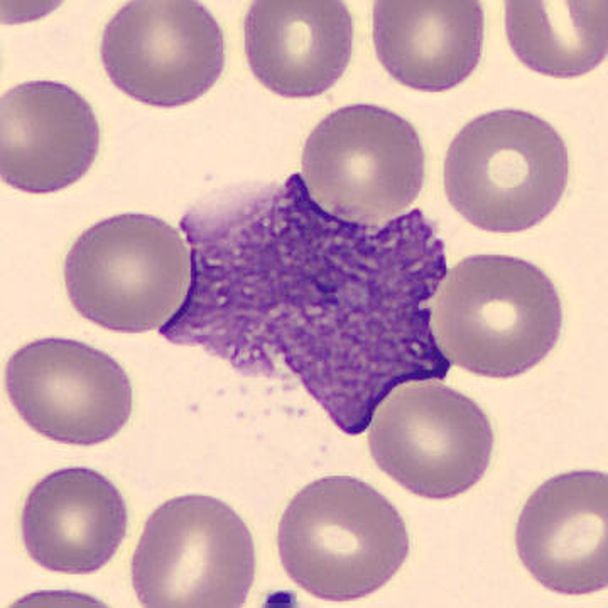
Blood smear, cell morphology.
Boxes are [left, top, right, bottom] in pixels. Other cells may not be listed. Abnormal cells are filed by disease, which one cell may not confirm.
Lysed cell: [159, 175, 456, 435]